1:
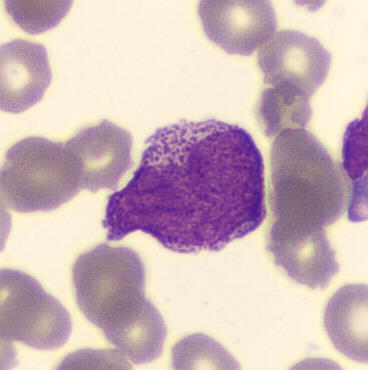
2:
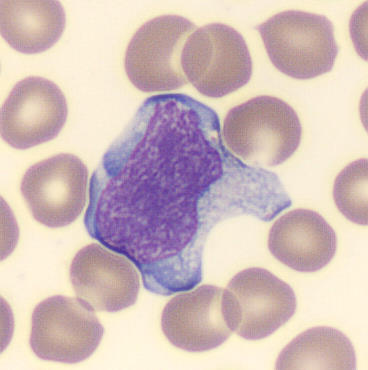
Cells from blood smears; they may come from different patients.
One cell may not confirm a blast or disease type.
1: acute promyelocytic leukemia (AML-M3) cell
2: hyperbasophilic/activated lymphocyte